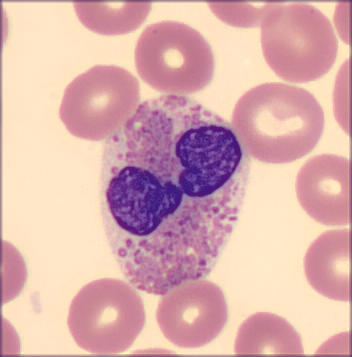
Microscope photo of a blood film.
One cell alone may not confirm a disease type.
Eosinophil.